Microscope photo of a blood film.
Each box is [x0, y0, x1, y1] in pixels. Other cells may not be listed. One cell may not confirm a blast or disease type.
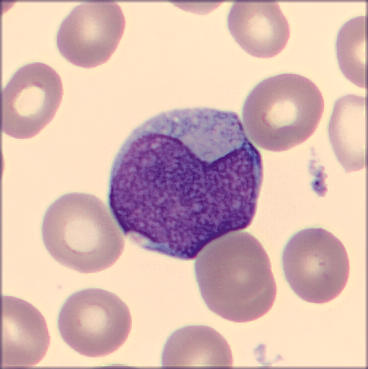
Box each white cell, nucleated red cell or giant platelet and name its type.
Myeloblast: [106, 103, 264, 259]